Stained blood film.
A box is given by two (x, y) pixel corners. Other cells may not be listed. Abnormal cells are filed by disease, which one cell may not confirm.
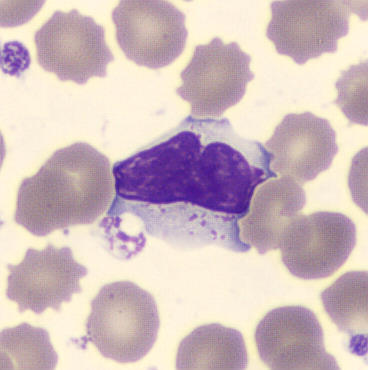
Large granular lymphocyte: (111, 111)-(267, 251)